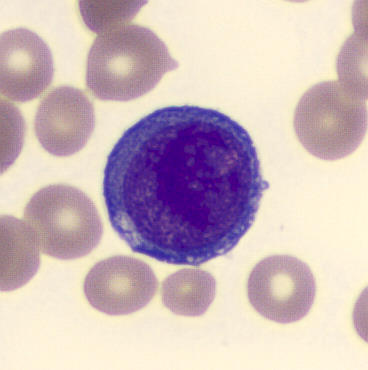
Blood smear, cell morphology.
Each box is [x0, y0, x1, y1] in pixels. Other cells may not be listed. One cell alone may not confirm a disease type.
Monoblast: [99, 99, 266, 267]